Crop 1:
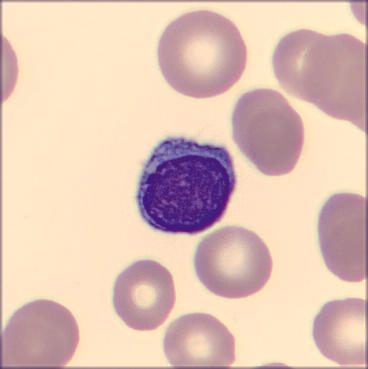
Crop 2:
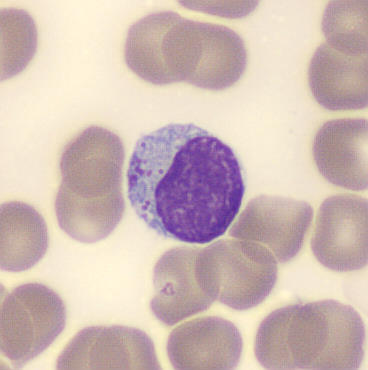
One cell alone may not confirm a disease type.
Separate pictures from peripheral blood smears.
Crop 1: chronic lymphocytic leukemia cell
Crop 2: large granular lymphocyte